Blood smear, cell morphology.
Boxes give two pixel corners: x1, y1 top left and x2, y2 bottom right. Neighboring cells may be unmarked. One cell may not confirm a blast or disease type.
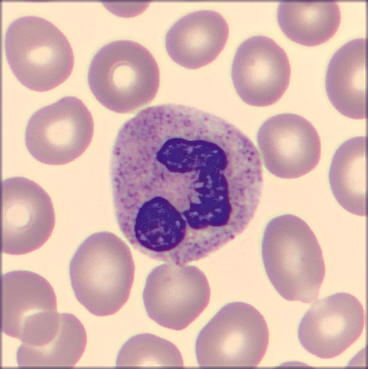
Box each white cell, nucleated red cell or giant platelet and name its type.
Neutrophil: x1=108 y1=101 x2=263 y2=265